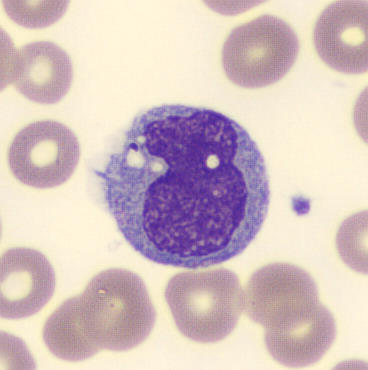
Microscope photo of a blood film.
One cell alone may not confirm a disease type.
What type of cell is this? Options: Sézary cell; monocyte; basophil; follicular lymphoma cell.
This is a monocyte.